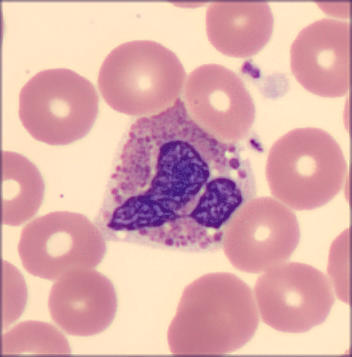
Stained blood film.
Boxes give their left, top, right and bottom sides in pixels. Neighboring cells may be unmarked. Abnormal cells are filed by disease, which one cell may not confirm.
Eosinophil: left=96, top=99, right=251, bottom=255